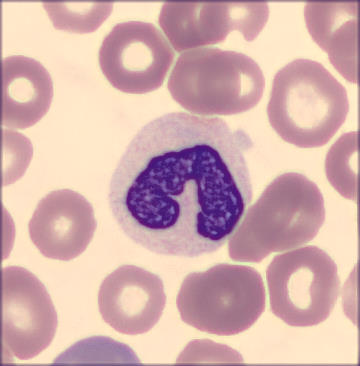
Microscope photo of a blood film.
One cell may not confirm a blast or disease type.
Cell type: neutrophil.